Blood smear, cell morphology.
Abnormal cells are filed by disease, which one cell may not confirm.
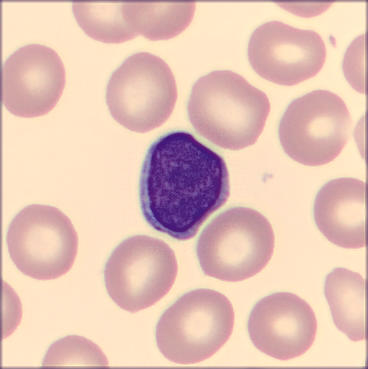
Lymphocyte.